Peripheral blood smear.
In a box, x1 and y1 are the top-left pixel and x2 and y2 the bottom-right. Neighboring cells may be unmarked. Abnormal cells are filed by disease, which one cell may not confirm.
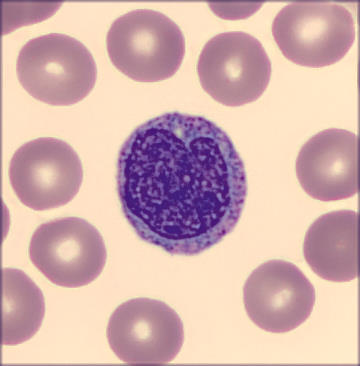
Monocyte: x1=113 y1=108 x2=249 y2=256